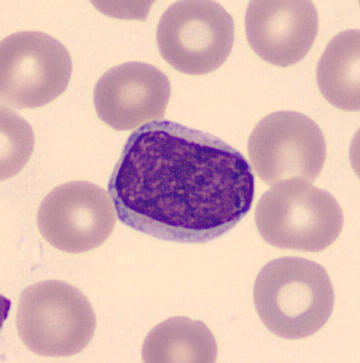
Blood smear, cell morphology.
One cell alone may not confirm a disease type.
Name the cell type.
Chronic lymphocytic leukemia cell.